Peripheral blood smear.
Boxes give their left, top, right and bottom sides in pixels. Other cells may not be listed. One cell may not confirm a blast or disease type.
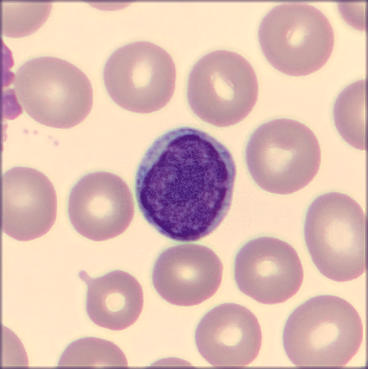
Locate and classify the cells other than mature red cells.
Chronic lymphocytic leukemia cell: left=134, top=126, right=236, bottom=242